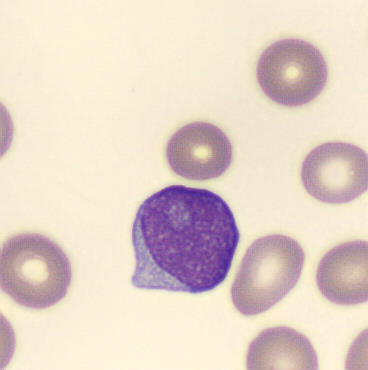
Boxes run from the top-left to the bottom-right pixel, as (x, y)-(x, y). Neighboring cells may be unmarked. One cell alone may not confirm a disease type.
Peripheral blood smear.
Undifferentiated blast: (128, 182)-(243, 295)